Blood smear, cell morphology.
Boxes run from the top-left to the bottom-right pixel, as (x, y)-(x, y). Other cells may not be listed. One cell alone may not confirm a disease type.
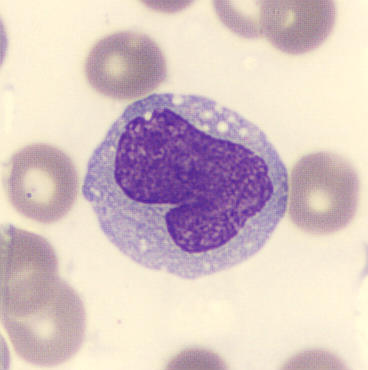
Monocyte: (81, 87)-(292, 279)